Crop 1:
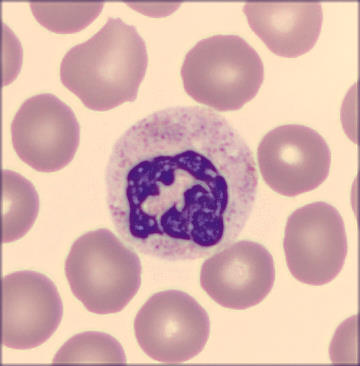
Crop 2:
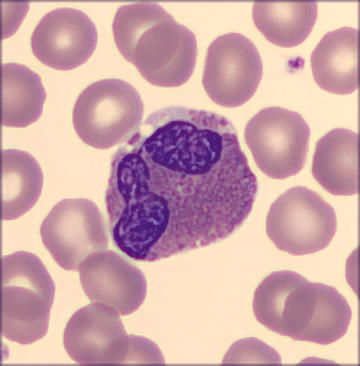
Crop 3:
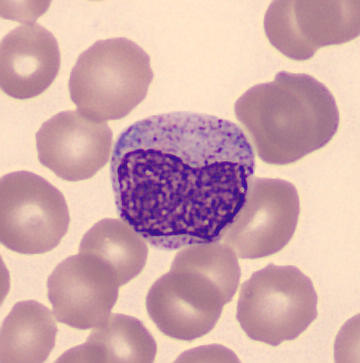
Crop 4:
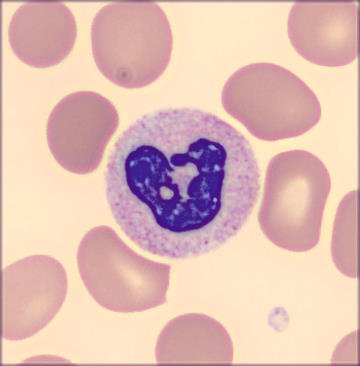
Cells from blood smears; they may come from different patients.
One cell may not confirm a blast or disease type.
Crop 1: neutrophil
Crop 2: eosinophil
Crop 3: myelocyte
Crop 4: neutrophil